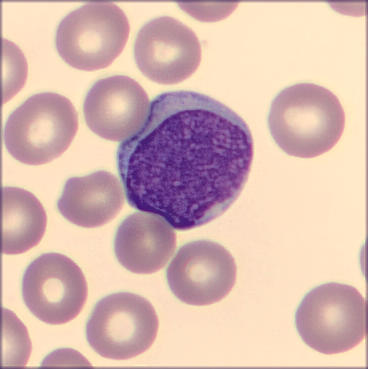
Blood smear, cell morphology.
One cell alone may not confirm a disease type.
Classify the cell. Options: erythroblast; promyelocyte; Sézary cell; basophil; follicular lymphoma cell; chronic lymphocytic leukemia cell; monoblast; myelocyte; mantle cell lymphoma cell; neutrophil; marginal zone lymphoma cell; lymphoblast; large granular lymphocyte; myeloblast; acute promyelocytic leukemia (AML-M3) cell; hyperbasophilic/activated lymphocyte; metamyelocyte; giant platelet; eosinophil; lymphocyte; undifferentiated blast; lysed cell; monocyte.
Undifferentiated blast.